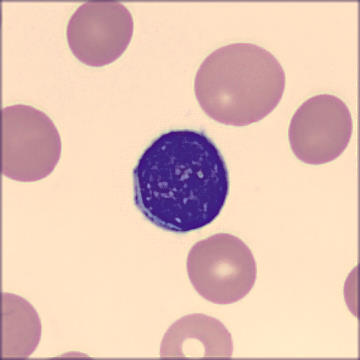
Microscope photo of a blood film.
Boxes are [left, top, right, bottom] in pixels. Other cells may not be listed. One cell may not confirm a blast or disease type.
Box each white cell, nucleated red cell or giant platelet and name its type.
Lymphoblast: [131, 126, 231, 234]